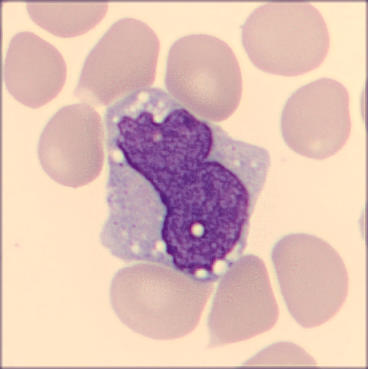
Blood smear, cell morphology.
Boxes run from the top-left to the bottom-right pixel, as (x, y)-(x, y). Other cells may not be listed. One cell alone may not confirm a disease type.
Monocyte: (99, 84)-(266, 281)